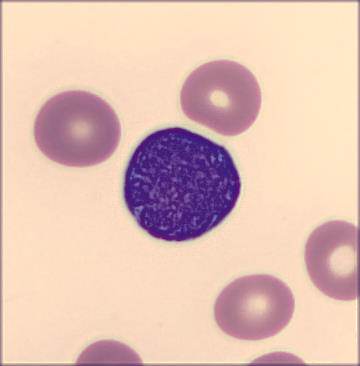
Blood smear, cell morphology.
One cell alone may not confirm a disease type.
This is a lymphoblast.